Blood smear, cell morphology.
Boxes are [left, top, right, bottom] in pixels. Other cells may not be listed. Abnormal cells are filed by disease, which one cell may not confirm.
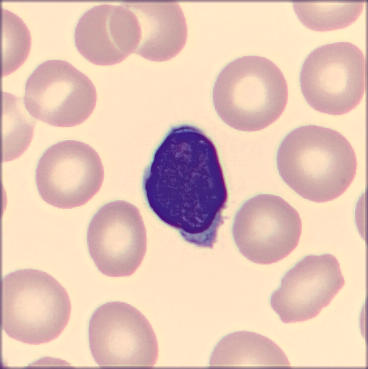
[141, 121, 229, 249]: Sézary cell